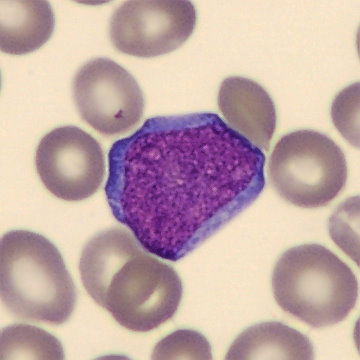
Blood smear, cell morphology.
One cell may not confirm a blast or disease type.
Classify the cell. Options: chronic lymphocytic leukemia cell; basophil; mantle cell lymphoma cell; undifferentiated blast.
This is an undifferentiated blast.